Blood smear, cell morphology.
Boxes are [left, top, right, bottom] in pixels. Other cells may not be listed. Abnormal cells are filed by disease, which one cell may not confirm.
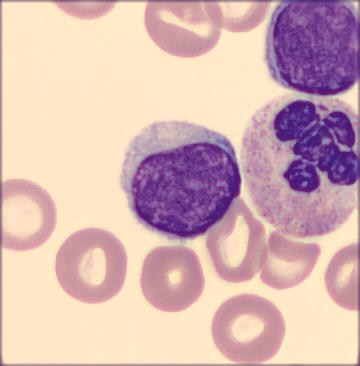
[121, 116, 240, 241]: chronic lymphocytic leukemia cell
[262, 0, 358, 97]: chronic lymphocytic leukemia cell